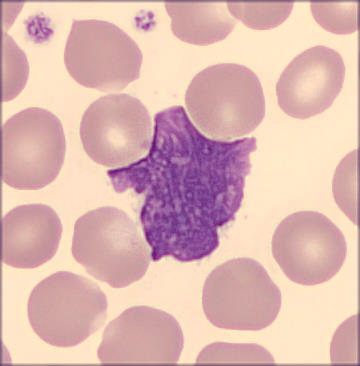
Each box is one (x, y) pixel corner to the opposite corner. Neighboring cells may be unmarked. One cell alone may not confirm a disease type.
Stained blood film.
Lysed cell: (114, 106) to (255, 263)